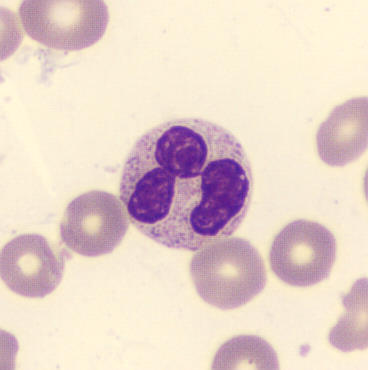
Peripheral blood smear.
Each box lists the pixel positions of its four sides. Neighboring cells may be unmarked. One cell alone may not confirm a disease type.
Neutrophil: left=118, top=115, right=256, bottom=255